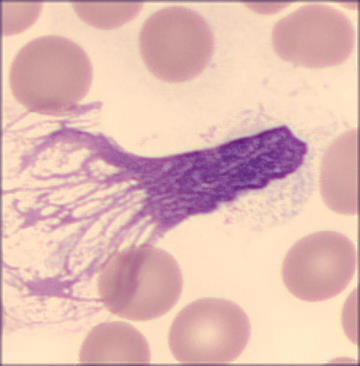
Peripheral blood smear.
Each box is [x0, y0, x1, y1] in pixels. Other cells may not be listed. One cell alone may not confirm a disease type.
Lysed cell: [4, 101, 321, 250]